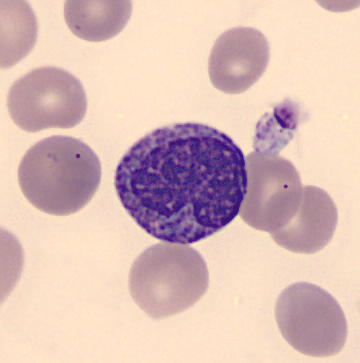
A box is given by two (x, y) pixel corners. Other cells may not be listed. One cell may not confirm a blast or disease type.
Peripheral blood smear.
Metamyelocyte: (113, 119)-(250, 247)